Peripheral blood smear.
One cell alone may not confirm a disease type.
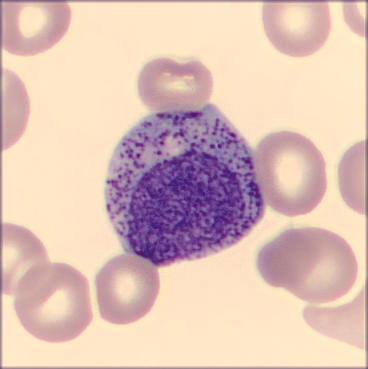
Myelocyte.